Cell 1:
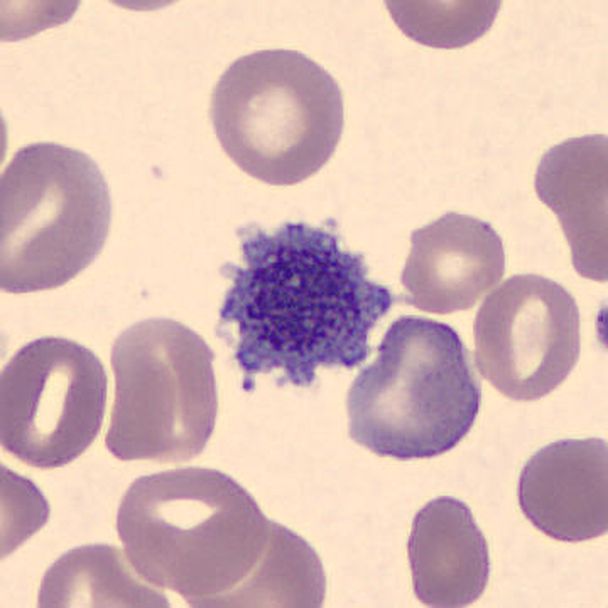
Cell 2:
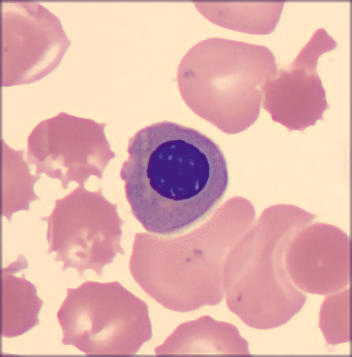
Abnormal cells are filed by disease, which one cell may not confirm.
Separate pictures from peripheral blood smears.
Cell 1: giant platelet
Cell 2: erythroblast